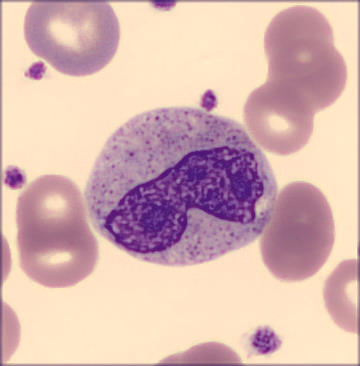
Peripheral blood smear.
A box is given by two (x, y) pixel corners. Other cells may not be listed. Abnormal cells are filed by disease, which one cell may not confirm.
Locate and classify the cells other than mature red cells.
Metamyelocyte: (81, 103)-(277, 269)